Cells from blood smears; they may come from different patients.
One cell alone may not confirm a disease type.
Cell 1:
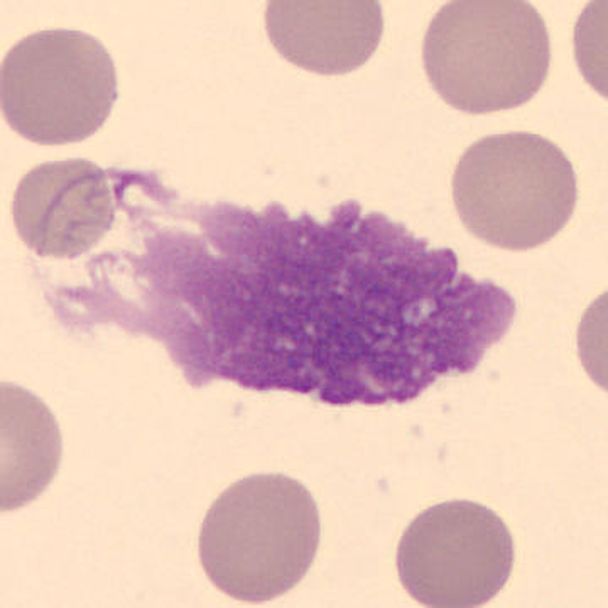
Lysed cell.
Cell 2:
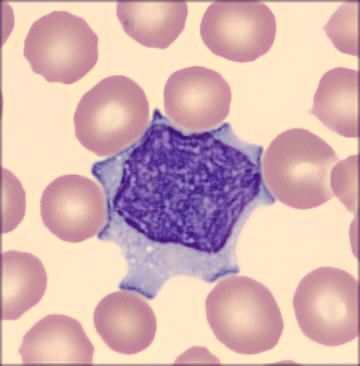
Marginal zone lymphoma cell.